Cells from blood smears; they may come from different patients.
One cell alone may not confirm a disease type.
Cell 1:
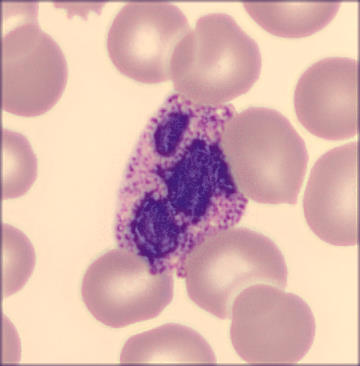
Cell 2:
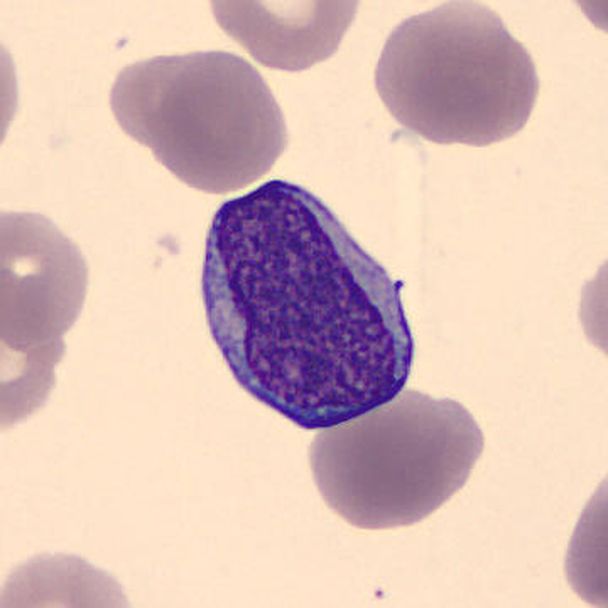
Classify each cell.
Cell 1: basophil
Cell 2: undifferentiated blast